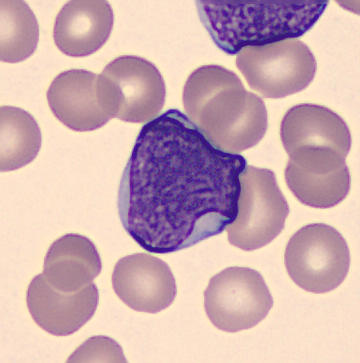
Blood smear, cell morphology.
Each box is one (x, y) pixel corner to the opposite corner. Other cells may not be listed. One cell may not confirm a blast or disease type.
(116, 107) to (248, 254): lymphoblast